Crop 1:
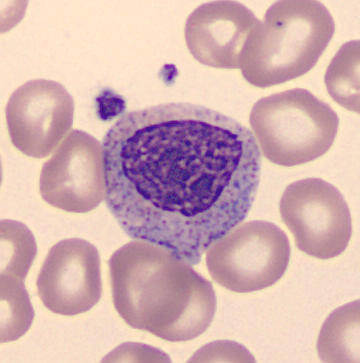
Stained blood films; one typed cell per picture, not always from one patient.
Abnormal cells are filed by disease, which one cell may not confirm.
Myelocyte.
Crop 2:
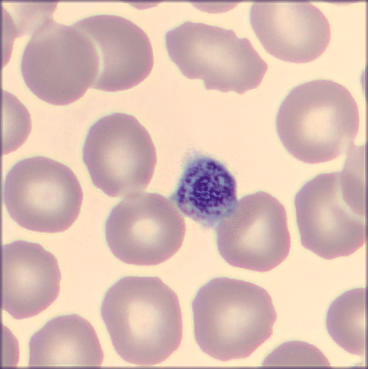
Giant platelet.